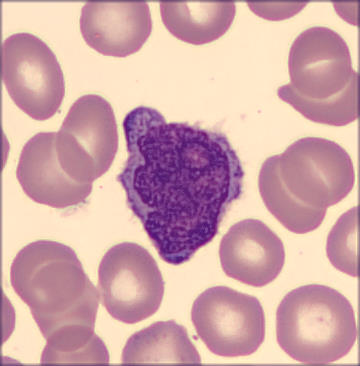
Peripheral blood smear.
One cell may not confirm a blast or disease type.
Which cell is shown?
The cell is a mantle cell lymphoma cell.